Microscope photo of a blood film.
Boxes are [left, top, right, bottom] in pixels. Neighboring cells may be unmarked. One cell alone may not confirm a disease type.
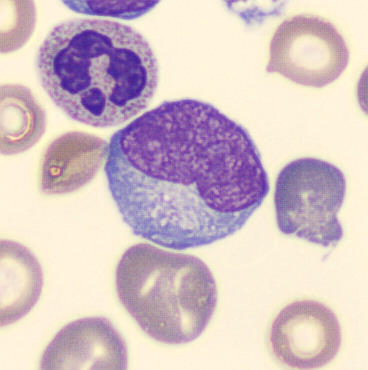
Neutrophil: [37, 5, 139, 128]
Hyperbasophilic/activated lymphocyte: [101, 96, 271, 254]